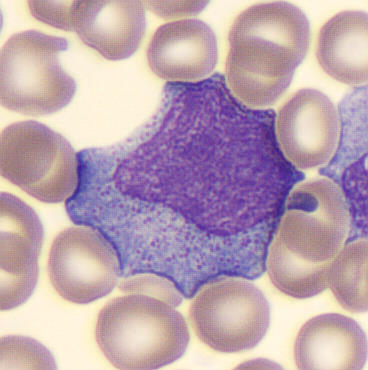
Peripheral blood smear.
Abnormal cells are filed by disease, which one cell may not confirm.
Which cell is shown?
Promyelocyte.